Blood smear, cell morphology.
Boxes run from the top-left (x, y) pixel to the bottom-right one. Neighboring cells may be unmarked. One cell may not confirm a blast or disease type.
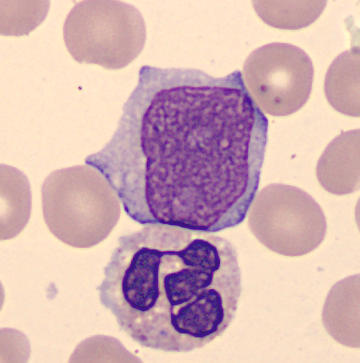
Mantle cell lymphoma cell: (88, 64) to (271, 235)